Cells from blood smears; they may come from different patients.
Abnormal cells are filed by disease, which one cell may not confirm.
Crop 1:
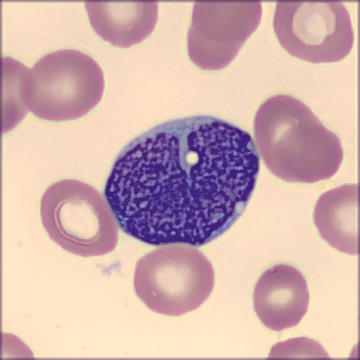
Undifferentiated blast.
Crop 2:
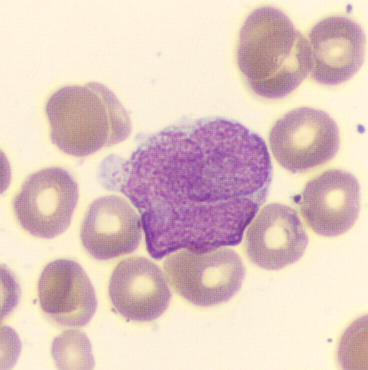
Acute promyelocytic leukemia (AML-M3) cell.
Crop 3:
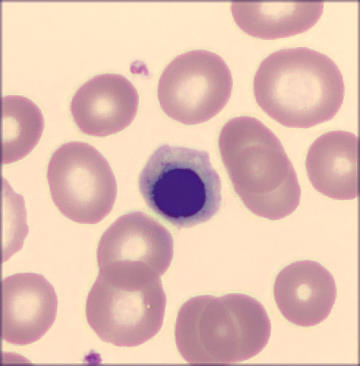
Erythroblast.
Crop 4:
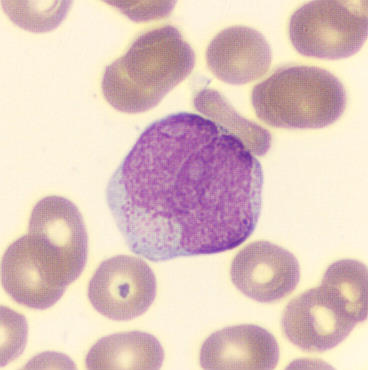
Acute promyelocytic leukemia (AML-M3) cell.
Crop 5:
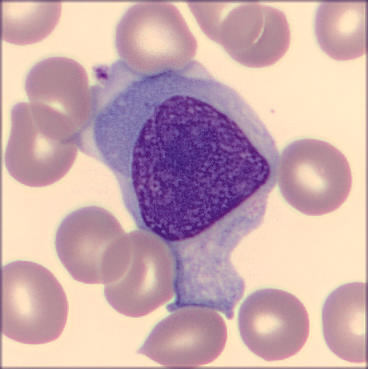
Hyperbasophilic/activated lymphocyte.
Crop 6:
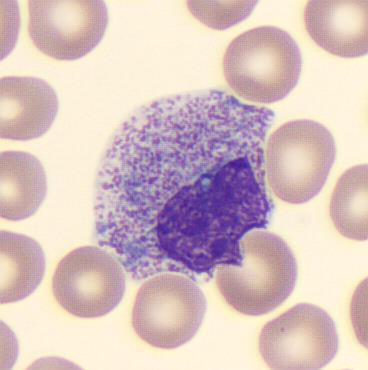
Metamyelocyte.
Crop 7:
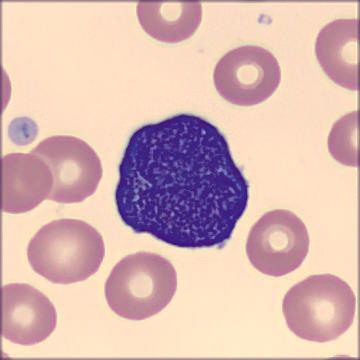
Acute promyelocytic leukemia (AML-M3) cell.
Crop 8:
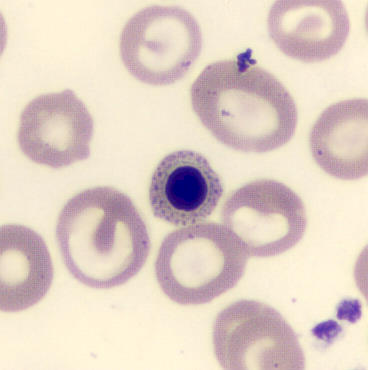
Erythroblast.